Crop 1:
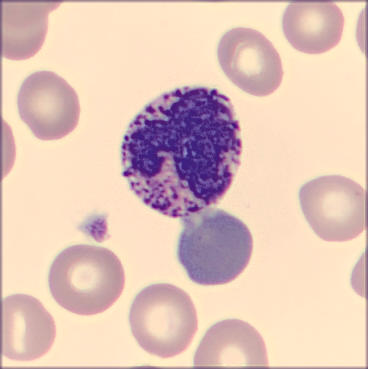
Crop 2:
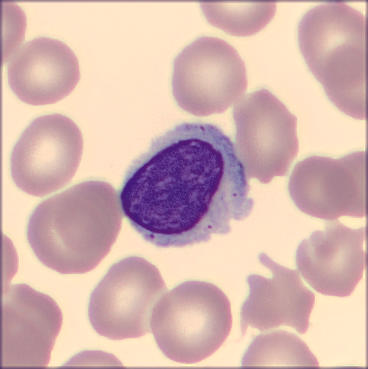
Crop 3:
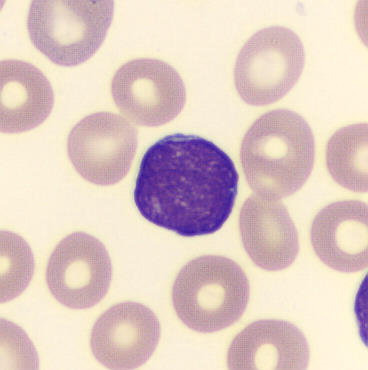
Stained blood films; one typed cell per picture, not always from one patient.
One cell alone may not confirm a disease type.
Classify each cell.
Crop 1: basophil
Crop 2: large granular lymphocyte
Crop 3: mantle cell lymphoma cell